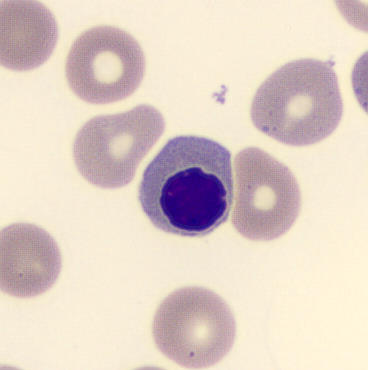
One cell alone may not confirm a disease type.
Blood smear, cell morphology.
Erythroblast.